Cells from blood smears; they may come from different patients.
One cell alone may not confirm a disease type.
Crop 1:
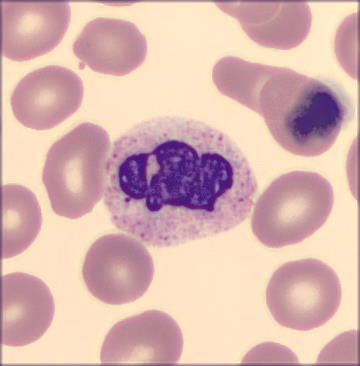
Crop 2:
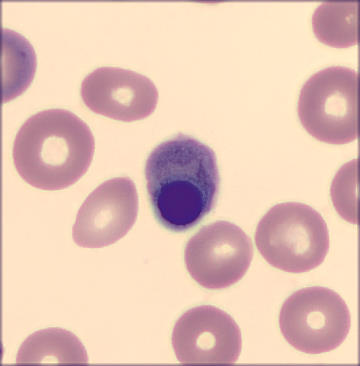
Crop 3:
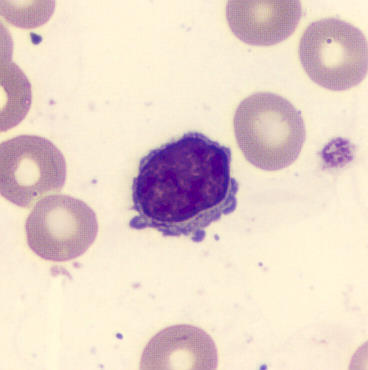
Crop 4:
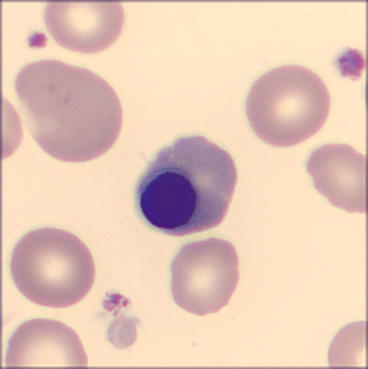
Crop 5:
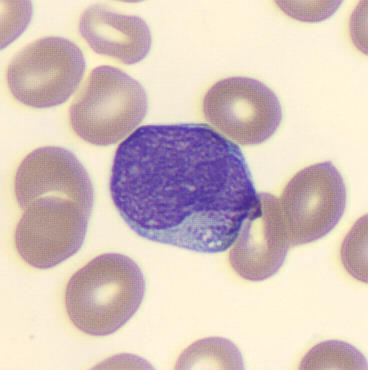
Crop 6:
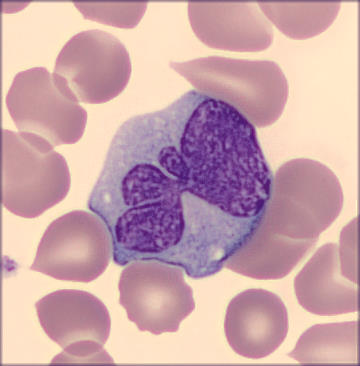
Crop 1: neutrophil
Crop 2: erythroblast
Crop 3: lymphocyte
Crop 4: erythroblast
Crop 5: myeloblast
Crop 6: monocyte